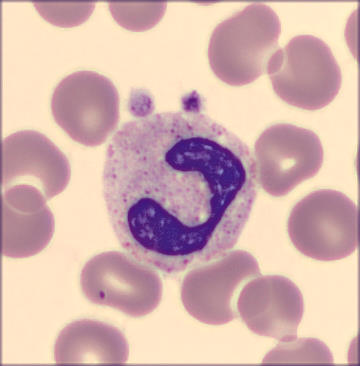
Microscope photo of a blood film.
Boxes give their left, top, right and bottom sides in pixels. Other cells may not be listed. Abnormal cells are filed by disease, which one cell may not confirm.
left=98, top=109, right=256, bottom=274: neutrophil